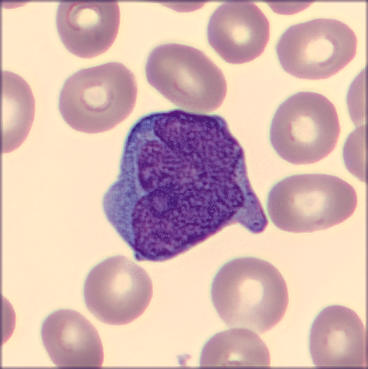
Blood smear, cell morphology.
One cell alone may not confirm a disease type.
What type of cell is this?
The cell is an acute promyelocytic leukemia (AML-M3) cell.